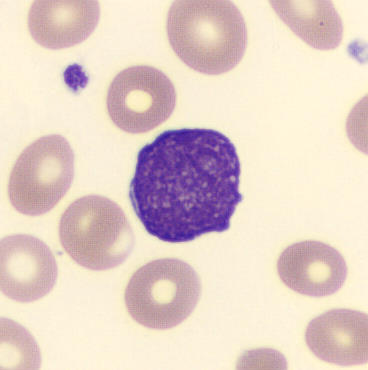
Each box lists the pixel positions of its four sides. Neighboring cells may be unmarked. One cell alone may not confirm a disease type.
Blood smear, cell morphology.
Mantle cell lymphoma cell: left=127, top=124, right=244, bottom=243